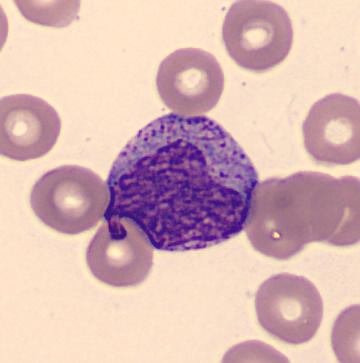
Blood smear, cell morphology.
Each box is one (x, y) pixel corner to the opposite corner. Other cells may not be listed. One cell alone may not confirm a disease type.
Myelocyte: (101, 111) to (259, 255)